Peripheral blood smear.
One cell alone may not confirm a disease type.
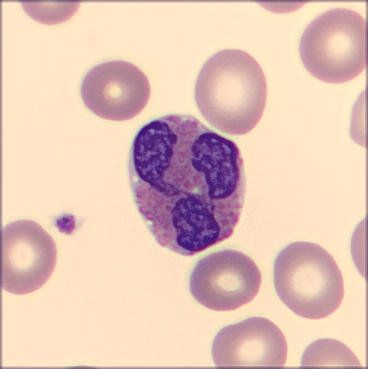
Eosinophil.